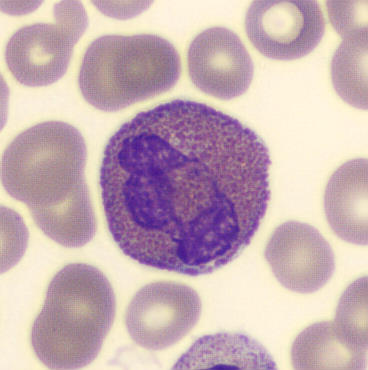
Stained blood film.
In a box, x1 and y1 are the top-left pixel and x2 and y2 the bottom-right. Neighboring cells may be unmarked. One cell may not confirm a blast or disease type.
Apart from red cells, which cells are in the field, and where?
Eosinophil: x1=94 y1=97 x2=275 y2=277